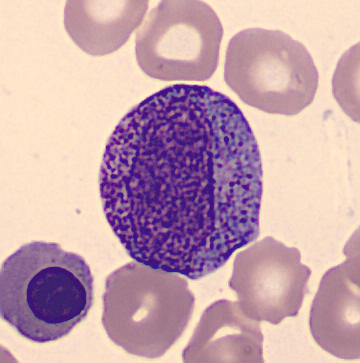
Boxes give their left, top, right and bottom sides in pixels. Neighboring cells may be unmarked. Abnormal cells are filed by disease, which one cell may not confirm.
Stained blood film.
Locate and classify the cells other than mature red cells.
Erythroblast: left=0, top=225, right=91, bottom=346
Promyelocyte: left=95, top=80, right=266, bottom=280